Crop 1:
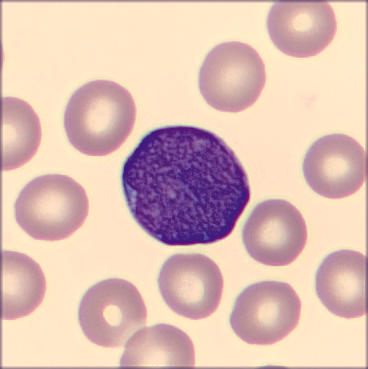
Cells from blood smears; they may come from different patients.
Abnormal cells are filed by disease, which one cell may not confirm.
Lymphoblast.
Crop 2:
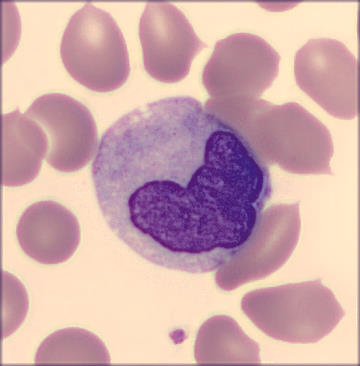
Monocyte.
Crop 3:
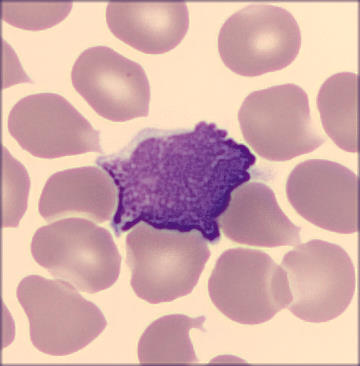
Lysed cell.